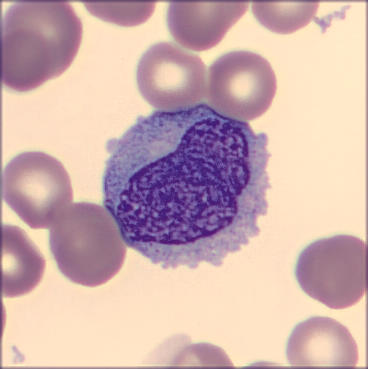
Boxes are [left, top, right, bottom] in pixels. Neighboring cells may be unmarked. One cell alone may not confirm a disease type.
Blood smear, cell morphology.
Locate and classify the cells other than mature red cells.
Monocyte: [99, 102, 271, 270]